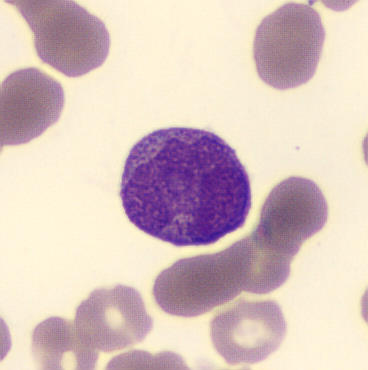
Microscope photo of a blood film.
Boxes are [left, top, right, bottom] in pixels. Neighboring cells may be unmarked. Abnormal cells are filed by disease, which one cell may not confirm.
Acute promyelocytic leukemia (AML-M3) cell: [118, 123, 254, 250]